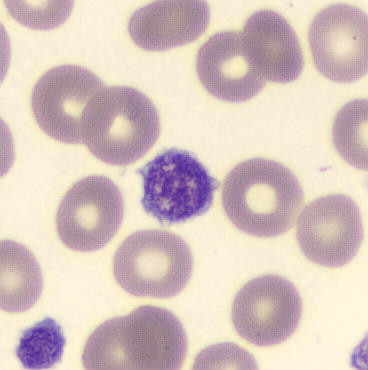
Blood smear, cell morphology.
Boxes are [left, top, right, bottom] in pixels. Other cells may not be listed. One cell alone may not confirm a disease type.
[134, 144, 218, 226]: giant platelet